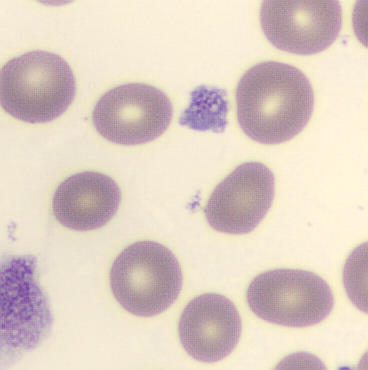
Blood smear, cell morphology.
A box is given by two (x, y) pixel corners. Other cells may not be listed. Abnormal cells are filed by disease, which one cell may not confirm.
(172, 46)-(227, 167): giant platelet